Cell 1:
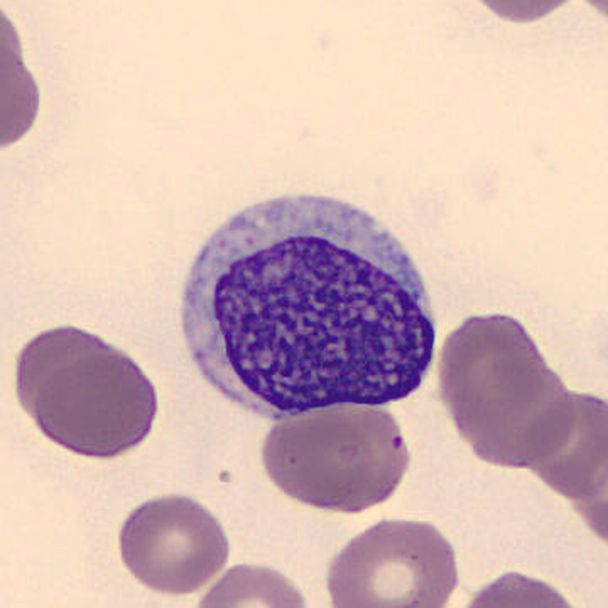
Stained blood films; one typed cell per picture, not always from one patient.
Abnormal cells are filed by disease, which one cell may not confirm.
Lymphocyte.
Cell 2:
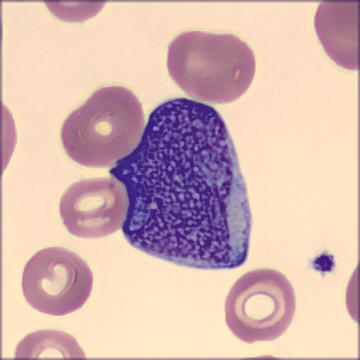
Undifferentiated blast.
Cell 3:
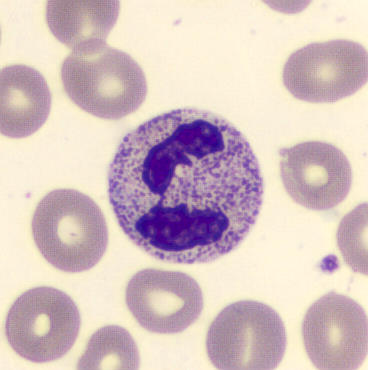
Neutrophil.